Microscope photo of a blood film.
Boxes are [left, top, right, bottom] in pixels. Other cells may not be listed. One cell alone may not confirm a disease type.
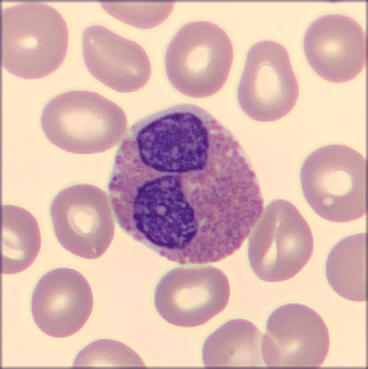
[105, 104, 263, 265]: eosinophil